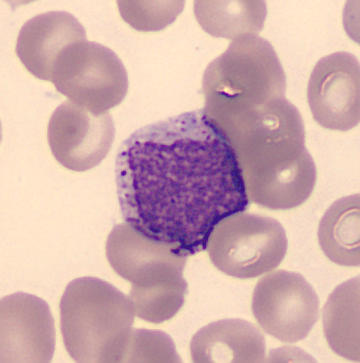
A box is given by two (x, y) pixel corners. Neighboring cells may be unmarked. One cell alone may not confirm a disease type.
Microscope photo of a blood film.
Myelocyte: (111, 110)-(247, 256)